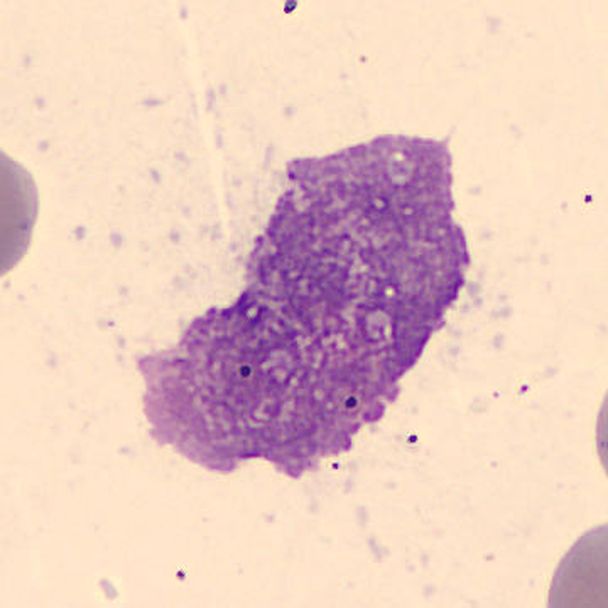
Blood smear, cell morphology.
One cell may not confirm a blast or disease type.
Lysed cell.